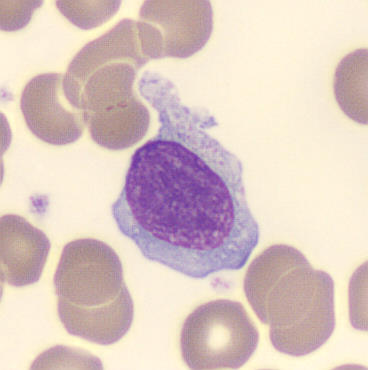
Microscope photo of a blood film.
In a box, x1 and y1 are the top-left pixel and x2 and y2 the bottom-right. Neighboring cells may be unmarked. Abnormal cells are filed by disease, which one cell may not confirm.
Large granular lymphocyte: x1=110 y1=106 x2=261 y2=279